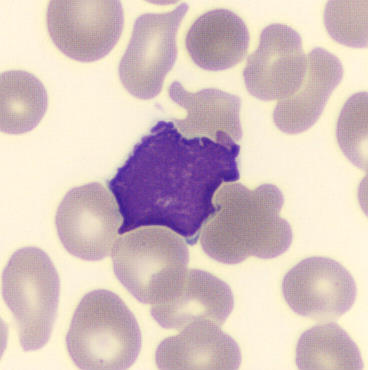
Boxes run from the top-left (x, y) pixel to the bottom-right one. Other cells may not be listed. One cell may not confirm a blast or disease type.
Microscope photo of a blood film.
Lysed cell: (107, 116) to (241, 244)